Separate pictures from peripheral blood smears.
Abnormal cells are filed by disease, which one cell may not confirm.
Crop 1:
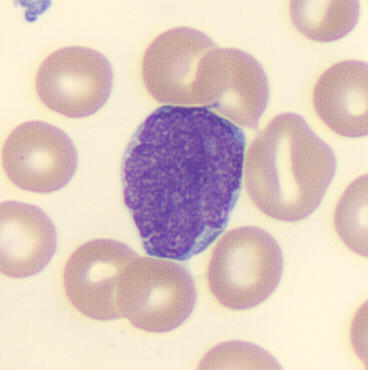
Lymphoblast.
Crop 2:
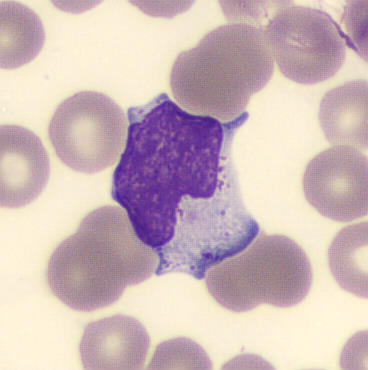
Large granular lymphocyte.
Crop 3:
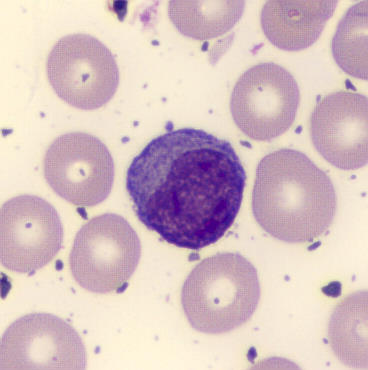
Lymphoblast.